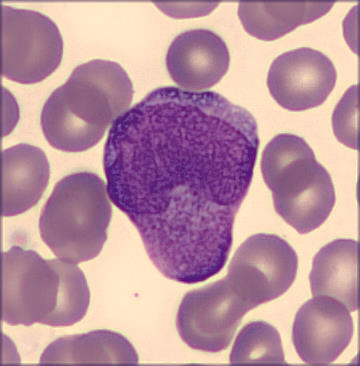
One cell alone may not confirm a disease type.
Peripheral blood smear.
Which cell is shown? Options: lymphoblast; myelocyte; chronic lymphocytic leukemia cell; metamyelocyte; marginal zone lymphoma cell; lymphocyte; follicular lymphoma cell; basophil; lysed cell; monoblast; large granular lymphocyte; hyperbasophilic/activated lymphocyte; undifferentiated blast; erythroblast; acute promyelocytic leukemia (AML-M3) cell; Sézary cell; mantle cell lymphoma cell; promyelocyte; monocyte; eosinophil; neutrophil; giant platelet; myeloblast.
This is an acute promyelocytic leukemia (AML-M3) cell.